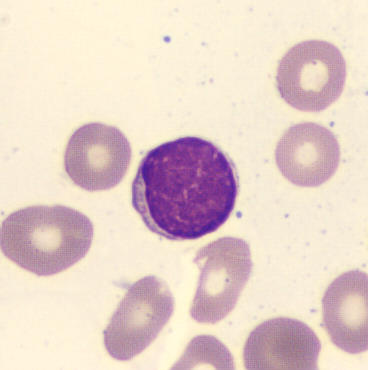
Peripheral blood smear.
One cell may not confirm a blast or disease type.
Lymphocyte.